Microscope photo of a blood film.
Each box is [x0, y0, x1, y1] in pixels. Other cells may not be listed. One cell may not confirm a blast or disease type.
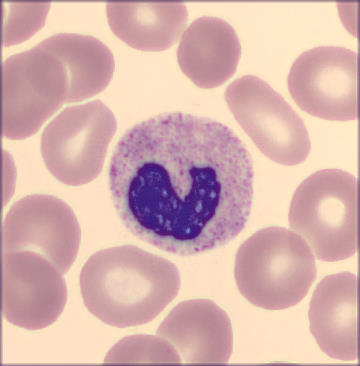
[107, 110, 254, 258]: neutrophil